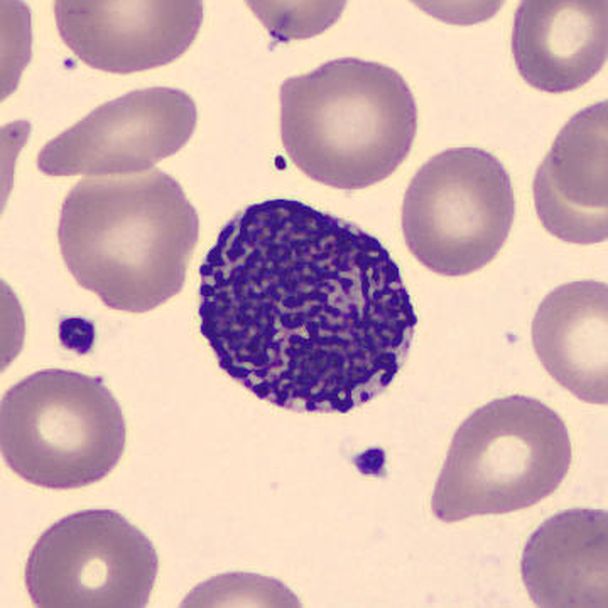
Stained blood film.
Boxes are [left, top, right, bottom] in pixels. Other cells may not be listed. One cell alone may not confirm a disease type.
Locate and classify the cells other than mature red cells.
Basophil: [194, 195, 421, 419]